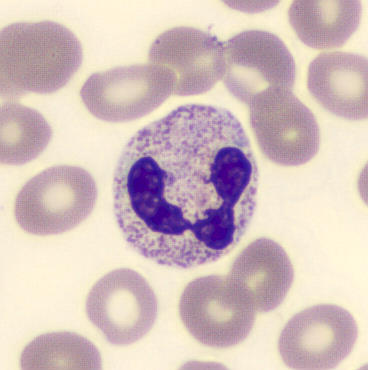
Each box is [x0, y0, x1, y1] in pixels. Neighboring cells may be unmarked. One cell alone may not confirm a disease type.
Stained blood film.
[111, 102, 260, 271]: neutrophil